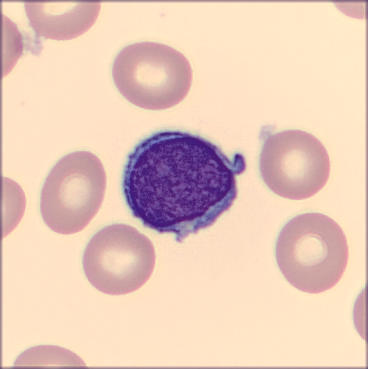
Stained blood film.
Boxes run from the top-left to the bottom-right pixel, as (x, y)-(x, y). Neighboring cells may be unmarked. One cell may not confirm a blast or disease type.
Lymphoblast: (120, 126)-(238, 240)